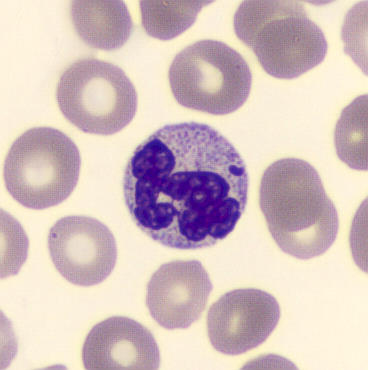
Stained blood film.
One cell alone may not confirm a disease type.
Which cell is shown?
Neutrophil.